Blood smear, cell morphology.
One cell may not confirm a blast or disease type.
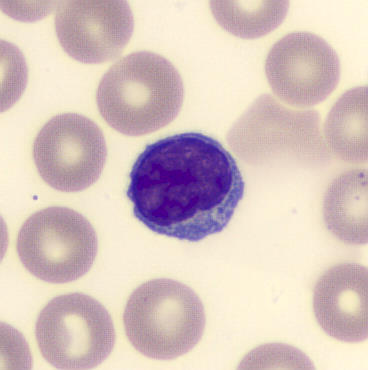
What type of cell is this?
Lymphocyte.